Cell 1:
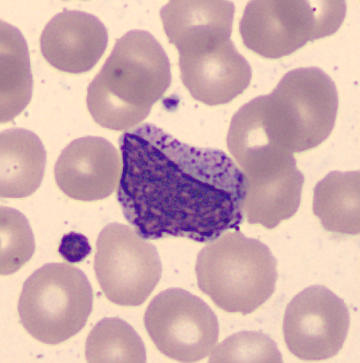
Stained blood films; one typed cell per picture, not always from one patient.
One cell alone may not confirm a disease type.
Myelocyte.
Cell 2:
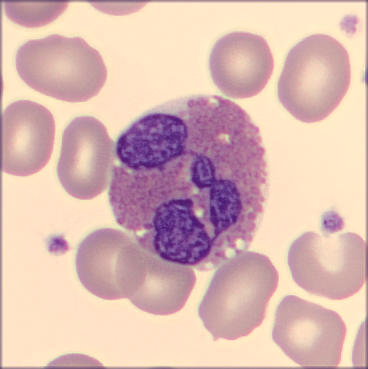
Eosinophil.
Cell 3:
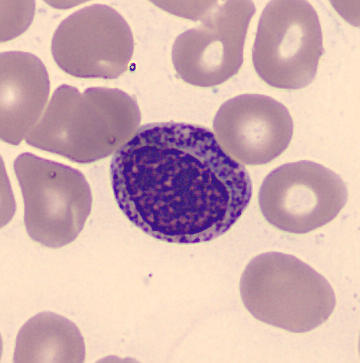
Myelocyte.
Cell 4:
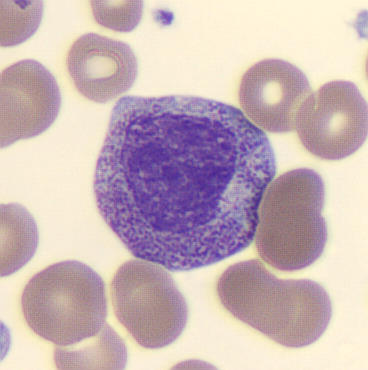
Promyelocyte.